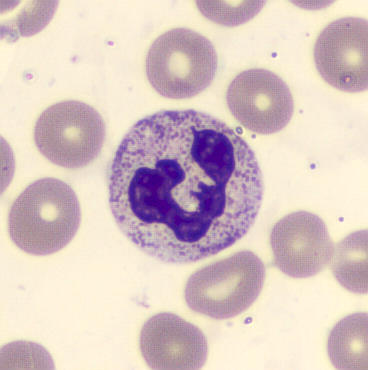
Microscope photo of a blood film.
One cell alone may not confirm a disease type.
Neutrophil.